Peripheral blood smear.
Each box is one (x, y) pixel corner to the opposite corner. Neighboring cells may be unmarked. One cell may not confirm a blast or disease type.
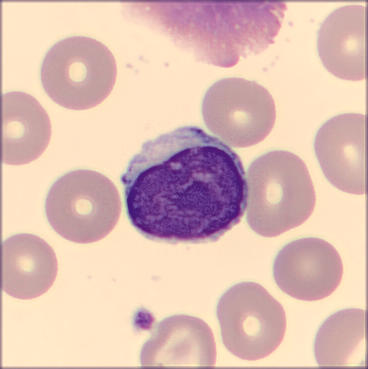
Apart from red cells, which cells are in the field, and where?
Chronic lymphocytic leukemia cell: (120, 124) to (249, 244)
Lysed cell: (146, 0) to (262, 65)